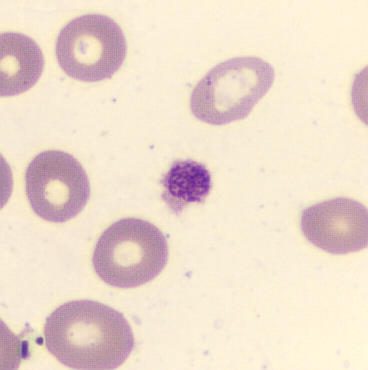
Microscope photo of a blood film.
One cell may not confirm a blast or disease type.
Classified as a giant platelet.